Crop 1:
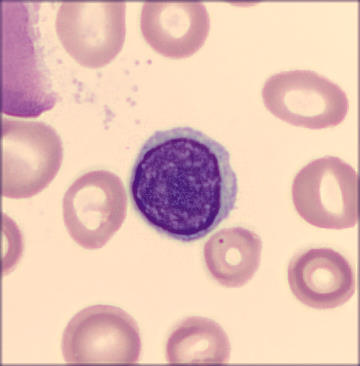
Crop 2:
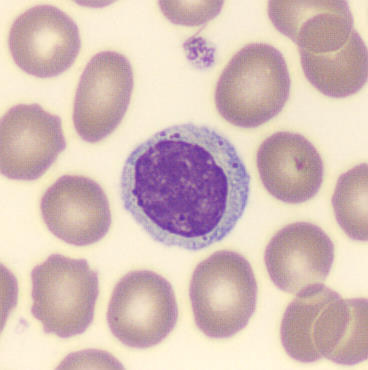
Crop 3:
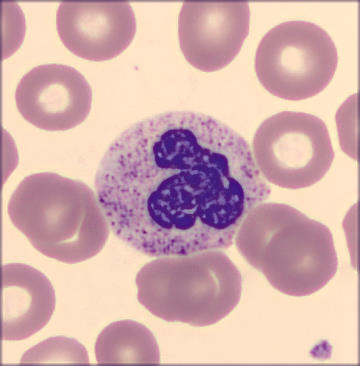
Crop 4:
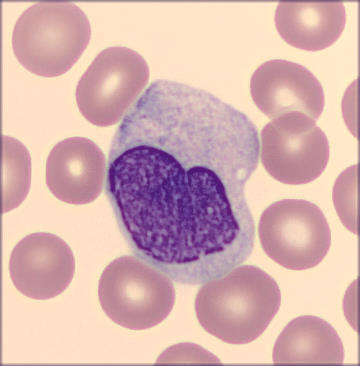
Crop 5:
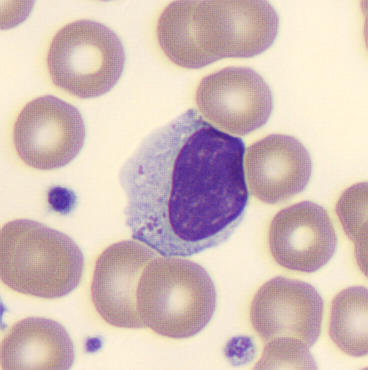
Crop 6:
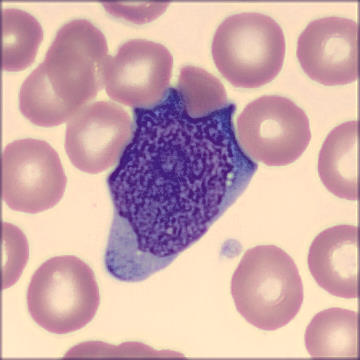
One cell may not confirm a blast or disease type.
Stained blood films; one typed cell per picture, not always from one patient.
Crop 1: chronic lymphocytic leukemia cell
Crop 2: large granular lymphocyte
Crop 3: neutrophil
Crop 4: monocyte
Crop 5: large granular lymphocyte
Crop 6: undifferentiated blast